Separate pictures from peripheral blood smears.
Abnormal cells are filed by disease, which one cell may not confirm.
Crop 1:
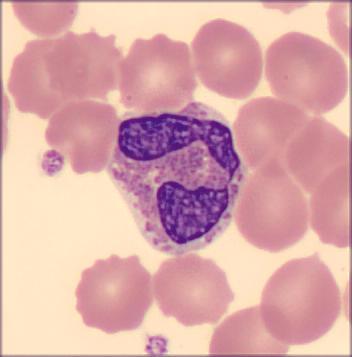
Eosinophil.
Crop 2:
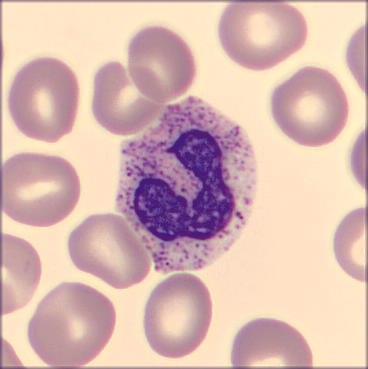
Neutrophil.
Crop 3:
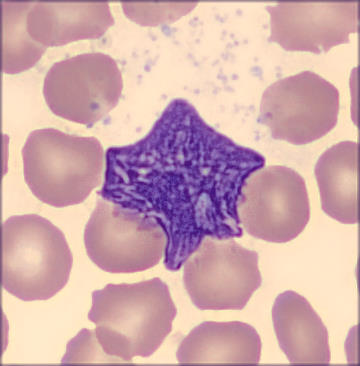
Lysed cell.
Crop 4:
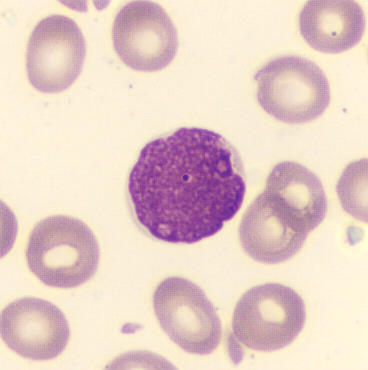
Lymphoblast.